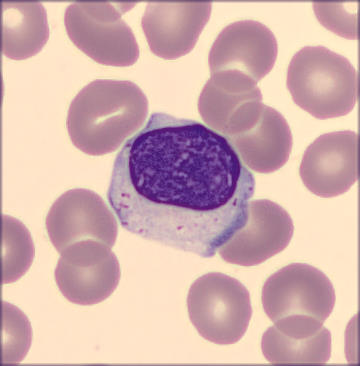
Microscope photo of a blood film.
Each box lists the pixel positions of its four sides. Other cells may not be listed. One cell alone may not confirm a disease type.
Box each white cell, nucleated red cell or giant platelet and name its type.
Large granular lymphocyte: left=105, top=111, right=253, bottom=259